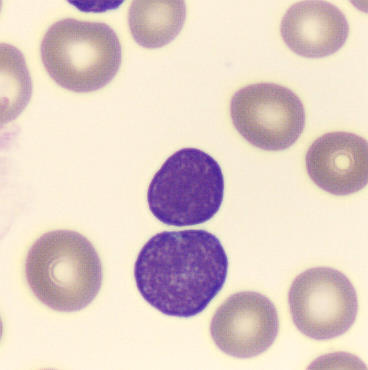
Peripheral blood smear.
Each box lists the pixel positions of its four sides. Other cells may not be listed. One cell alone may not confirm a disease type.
left=131, top=226, right=229, bottom=317: follicular lymphoma cell
left=143, top=145, right=227, bottom=227: follicular lymphoma cell